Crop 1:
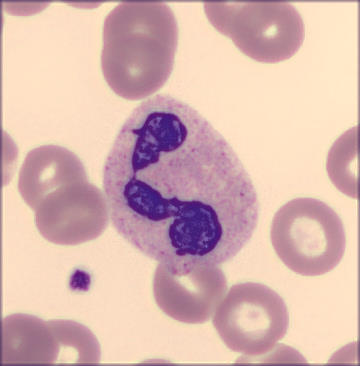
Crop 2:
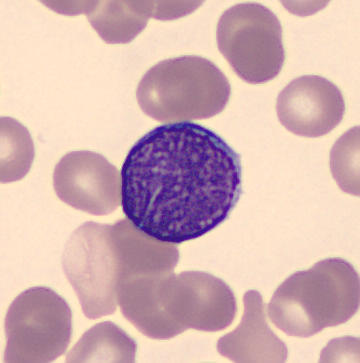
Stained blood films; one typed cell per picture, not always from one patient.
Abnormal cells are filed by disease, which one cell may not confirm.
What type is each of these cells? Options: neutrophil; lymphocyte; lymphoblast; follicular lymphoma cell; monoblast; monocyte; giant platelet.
Crop 1: neutrophil
Crop 2: lymphoblast